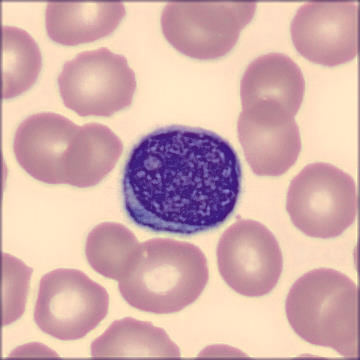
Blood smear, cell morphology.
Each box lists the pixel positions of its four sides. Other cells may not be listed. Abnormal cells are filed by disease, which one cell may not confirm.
left=121, top=121, right=244, bottom=236: mantle cell lymphoma cell